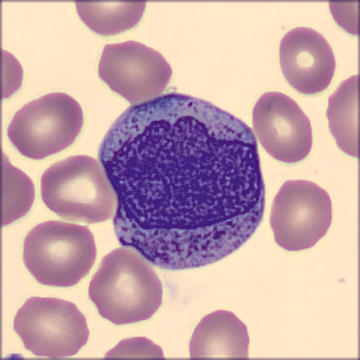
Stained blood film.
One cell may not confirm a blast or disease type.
Acute promyelocytic leukemia (AML-M3) cell.